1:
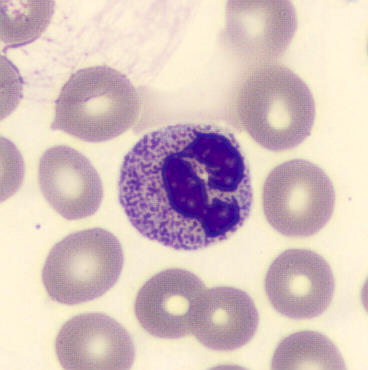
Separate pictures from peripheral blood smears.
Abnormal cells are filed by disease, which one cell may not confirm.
Neutrophil.
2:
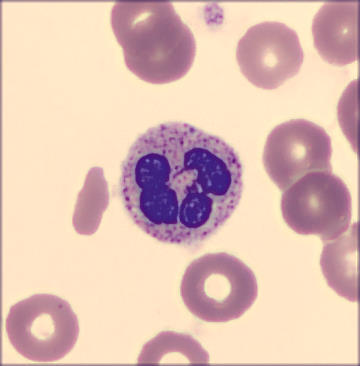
Neutrophil.
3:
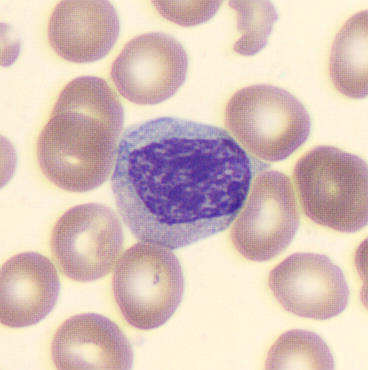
Myelocyte.